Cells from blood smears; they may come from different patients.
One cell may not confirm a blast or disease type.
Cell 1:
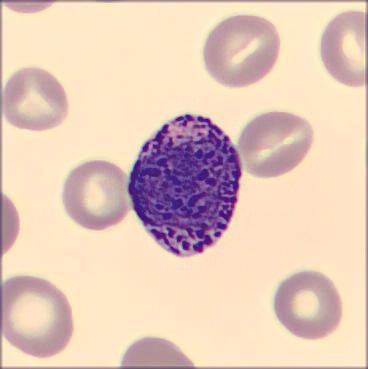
Basophil.
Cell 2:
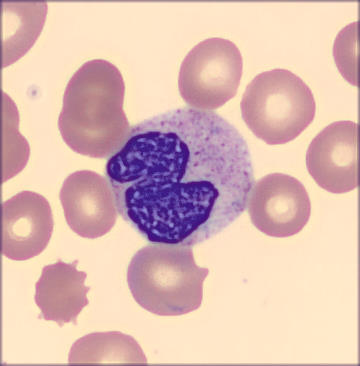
Neutrophil.